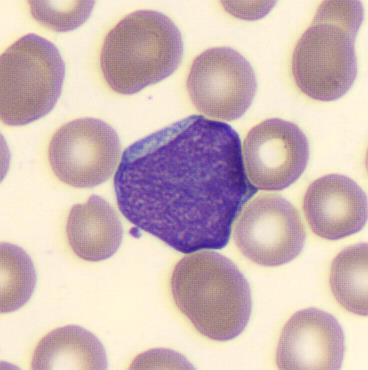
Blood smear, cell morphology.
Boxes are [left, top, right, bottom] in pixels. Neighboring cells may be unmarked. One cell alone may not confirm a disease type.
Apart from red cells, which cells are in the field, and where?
Myeloblast: [113, 110, 252, 256]